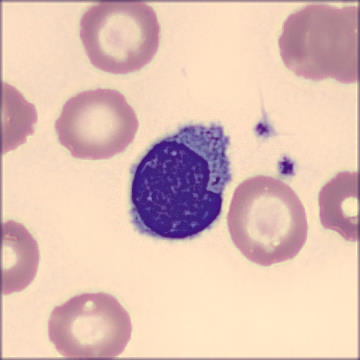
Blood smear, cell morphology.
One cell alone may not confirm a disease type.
Large granular lymphocyte.